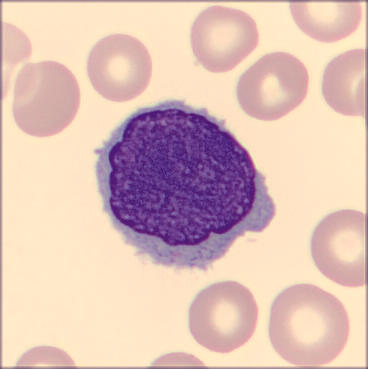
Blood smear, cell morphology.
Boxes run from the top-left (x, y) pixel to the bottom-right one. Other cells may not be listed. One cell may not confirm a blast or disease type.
Sézary cell: (93, 100) to (270, 273)